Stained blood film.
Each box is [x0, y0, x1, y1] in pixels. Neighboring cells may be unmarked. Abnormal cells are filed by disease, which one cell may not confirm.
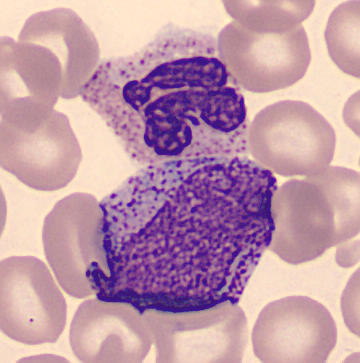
Promyelocyte: [82, 158, 268, 363]